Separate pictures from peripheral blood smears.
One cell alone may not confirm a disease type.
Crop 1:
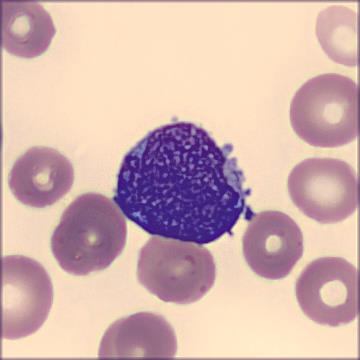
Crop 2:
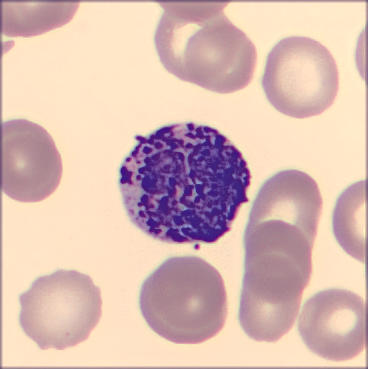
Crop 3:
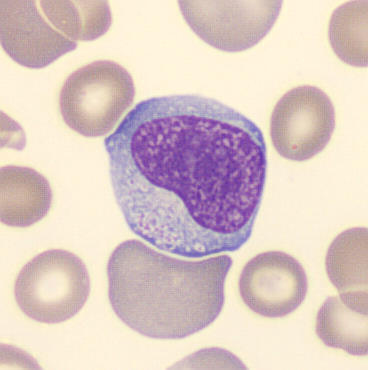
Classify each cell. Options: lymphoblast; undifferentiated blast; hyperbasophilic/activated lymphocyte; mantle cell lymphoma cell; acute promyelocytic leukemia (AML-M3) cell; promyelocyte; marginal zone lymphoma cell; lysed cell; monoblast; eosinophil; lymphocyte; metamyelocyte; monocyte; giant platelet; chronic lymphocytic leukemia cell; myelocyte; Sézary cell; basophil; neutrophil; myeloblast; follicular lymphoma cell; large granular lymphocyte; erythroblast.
Crop 1: undifferentiated blast
Crop 2: basophil
Crop 3: hyperbasophilic/activated lymphocyte